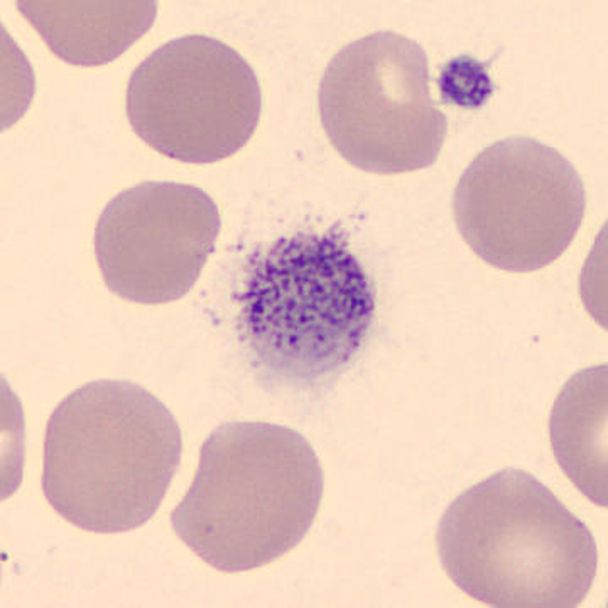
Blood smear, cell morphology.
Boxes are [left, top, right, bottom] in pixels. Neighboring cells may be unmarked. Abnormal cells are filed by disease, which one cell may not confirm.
Giant platelet: [230, 222, 378, 392]